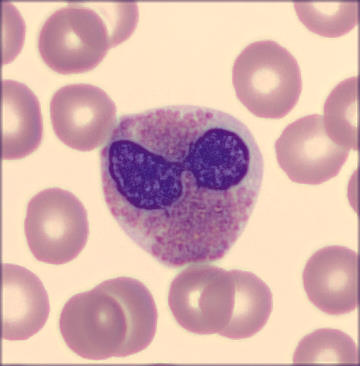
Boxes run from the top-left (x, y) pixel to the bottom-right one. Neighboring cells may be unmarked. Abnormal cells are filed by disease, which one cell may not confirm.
Stained blood film.
(98, 102) to (265, 267): eosinophil